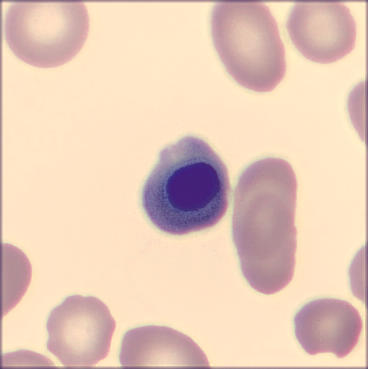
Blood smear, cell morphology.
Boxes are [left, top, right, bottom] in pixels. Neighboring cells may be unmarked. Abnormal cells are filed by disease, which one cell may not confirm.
Erythroblast: [141, 135, 230, 237]